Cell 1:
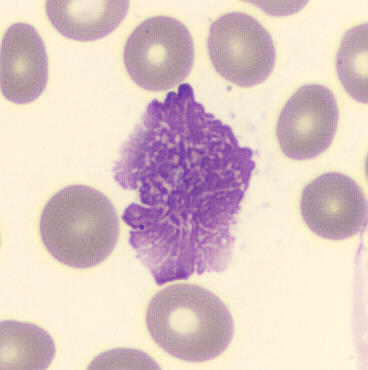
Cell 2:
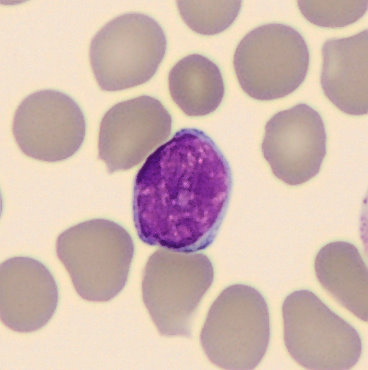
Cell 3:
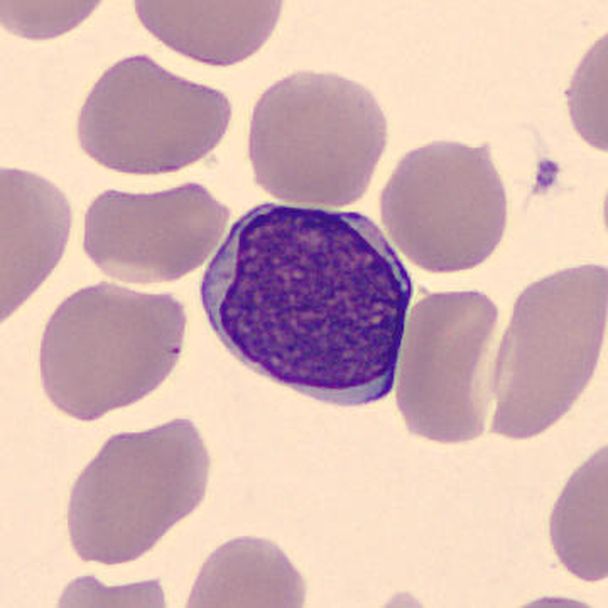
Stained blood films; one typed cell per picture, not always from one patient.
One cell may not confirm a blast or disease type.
Cell 1: lysed cell
Cell 2: chronic lymphocytic leukemia cell
Cell 3: marginal zone lymphoma cell